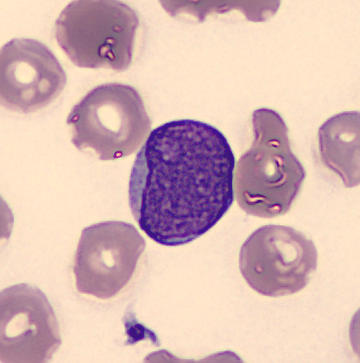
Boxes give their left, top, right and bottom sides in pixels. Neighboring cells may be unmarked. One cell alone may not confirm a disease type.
Microscope photo of a blood film.
left=126, top=117, right=236, bottom=246: myeloblast
left=147, top=0, right=266, bottom=22: myeloblast